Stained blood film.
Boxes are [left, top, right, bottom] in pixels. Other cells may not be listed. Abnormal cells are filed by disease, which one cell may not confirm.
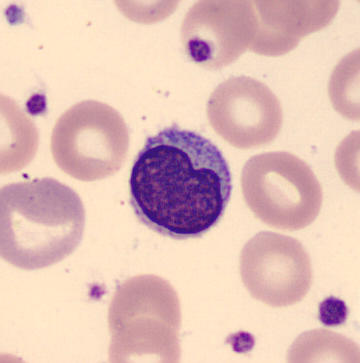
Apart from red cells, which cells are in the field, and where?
Marginal zone lymphoma cell: [127, 124, 234, 239]